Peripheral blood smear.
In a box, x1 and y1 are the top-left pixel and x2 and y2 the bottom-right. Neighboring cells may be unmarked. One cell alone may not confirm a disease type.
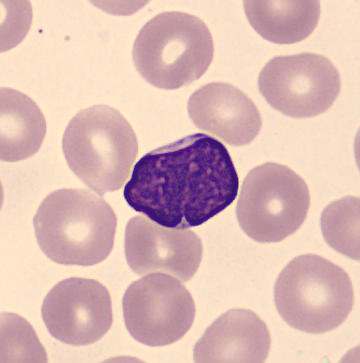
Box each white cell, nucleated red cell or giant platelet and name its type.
Follicular lymphoma cell: x1=123 y1=131 x2=239 y2=228